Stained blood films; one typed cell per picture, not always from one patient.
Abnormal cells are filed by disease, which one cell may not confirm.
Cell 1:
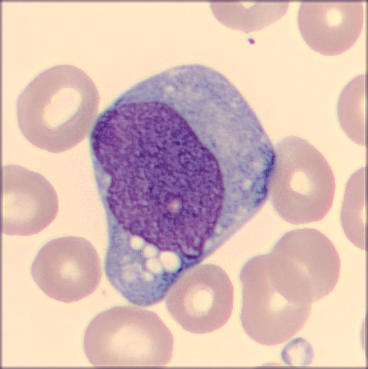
Monoblast.
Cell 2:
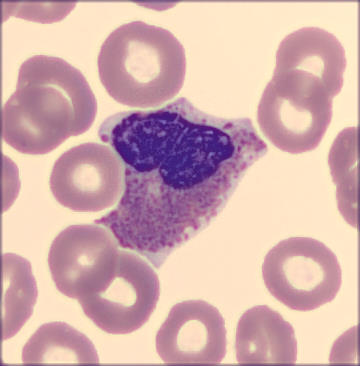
Eosinophil.
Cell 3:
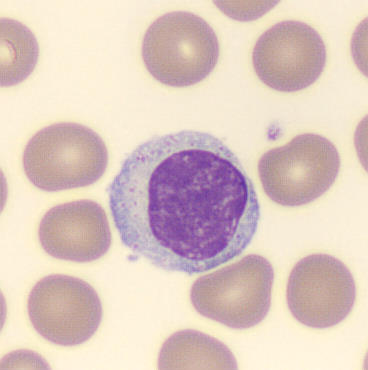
Large granular lymphocyte.
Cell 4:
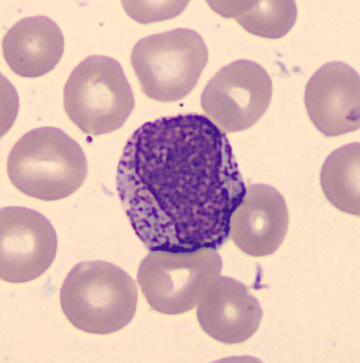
Myelocyte.